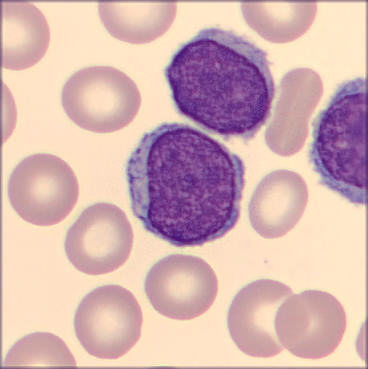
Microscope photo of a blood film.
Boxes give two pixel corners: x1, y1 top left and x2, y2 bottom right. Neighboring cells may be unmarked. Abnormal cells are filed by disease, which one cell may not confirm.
3 cells are marked: marginal zone lymphoma cell (3).
Marginal zone lymphoma cell: x1=124 y1=122 x2=245 y2=247
Marginal zone lymphoma cell: x1=144 y1=19 x2=287 y2=130
Marginal zone lymphoma cell: x1=308 y1=56 x2=359 y2=206